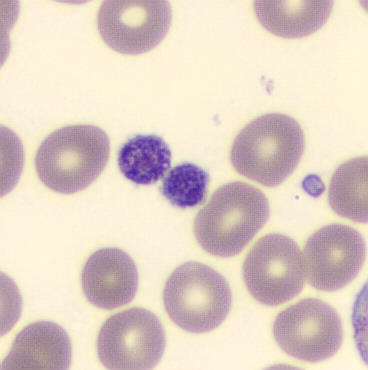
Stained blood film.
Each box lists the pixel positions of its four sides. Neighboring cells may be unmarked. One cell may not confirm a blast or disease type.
Giant platelet: left=96, top=113, right=161, bottom=188